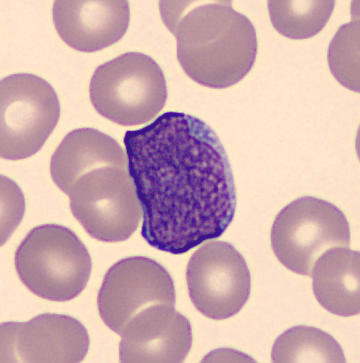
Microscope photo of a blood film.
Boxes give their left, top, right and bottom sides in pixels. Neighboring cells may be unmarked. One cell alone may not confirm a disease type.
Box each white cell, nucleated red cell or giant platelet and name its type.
Lymphoblast: left=124, top=110, right=238, bottom=255